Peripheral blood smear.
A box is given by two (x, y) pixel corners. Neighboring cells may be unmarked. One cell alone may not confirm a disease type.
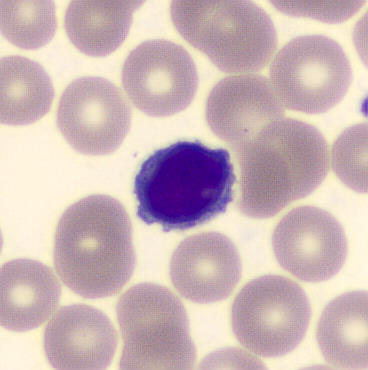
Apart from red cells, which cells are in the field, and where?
Lymphocyte: (133, 136)-(235, 231)